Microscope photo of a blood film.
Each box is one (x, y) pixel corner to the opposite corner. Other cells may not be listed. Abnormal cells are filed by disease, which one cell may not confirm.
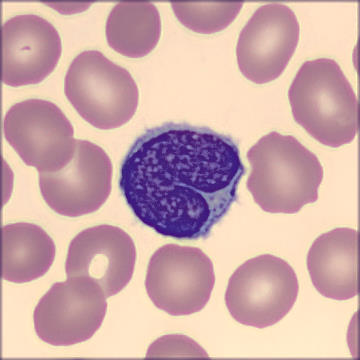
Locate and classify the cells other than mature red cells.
Chronic lymphocytic leukemia cell: (118, 119) to (245, 242)